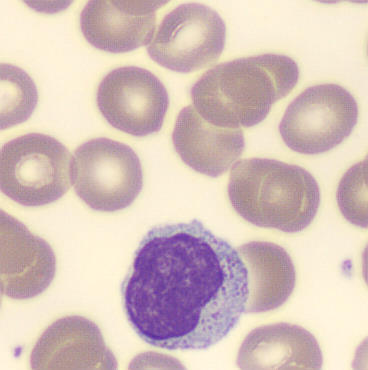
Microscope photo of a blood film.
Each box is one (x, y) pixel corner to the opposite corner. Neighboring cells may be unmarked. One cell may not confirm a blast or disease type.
Large granular lymphocyte: (119, 216) to (249, 352)